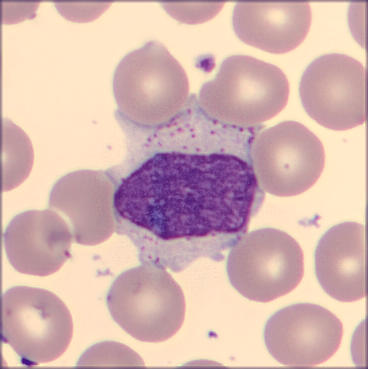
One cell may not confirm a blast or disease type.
Stained blood film.
Large granular lymphocyte.